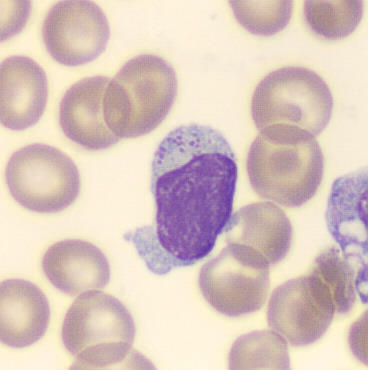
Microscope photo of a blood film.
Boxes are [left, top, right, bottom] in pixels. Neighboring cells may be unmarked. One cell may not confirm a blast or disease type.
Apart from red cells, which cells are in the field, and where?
Large granular lymphocyte: [127, 118, 240, 275]
Large granular lymphocyte: [321, 160, 368, 322]